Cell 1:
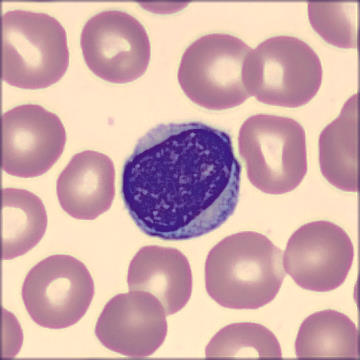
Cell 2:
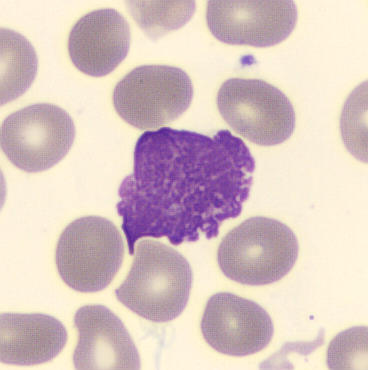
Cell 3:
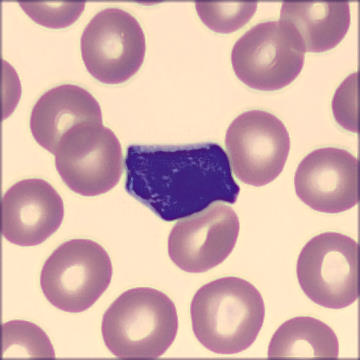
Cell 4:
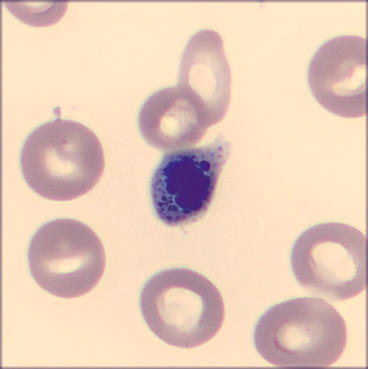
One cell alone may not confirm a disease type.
Stained blood films; one typed cell per picture, not always from one patient.
Cell 1: chronic lymphocytic leukemia cell
Cell 2: lysed cell
Cell 3: chronic lymphocytic leukemia cell
Cell 4: erythroblast